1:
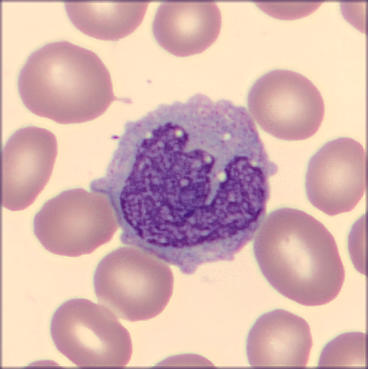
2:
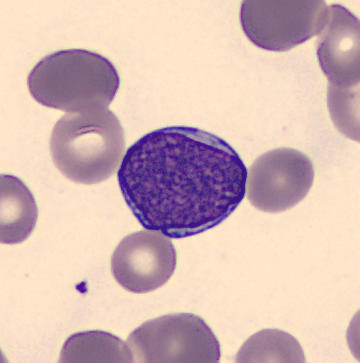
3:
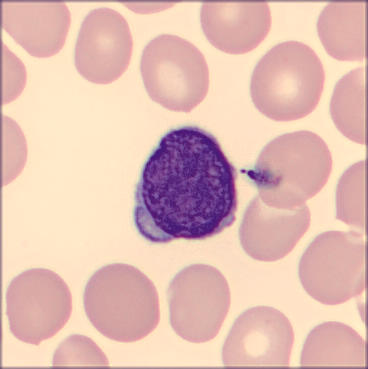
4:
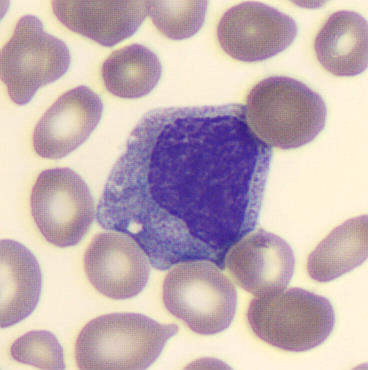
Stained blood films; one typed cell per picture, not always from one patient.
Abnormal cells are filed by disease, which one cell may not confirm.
1: monocyte
2: lymphoblast
3: Sézary cell
4: myelocyte